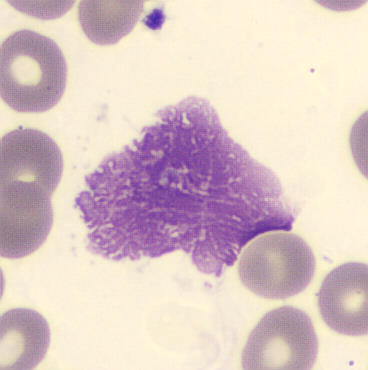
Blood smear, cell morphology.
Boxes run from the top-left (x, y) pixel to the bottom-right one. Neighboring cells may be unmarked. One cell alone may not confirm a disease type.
Lysed cell: (72, 97) to (295, 280)